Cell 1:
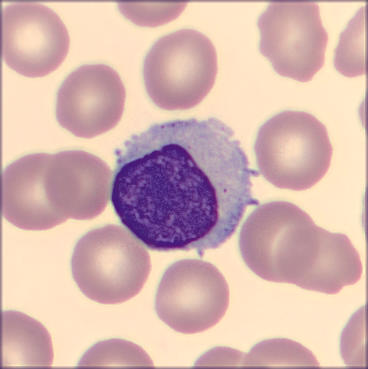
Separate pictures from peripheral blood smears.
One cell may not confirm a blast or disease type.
Hyperbasophilic/activated lymphocyte.
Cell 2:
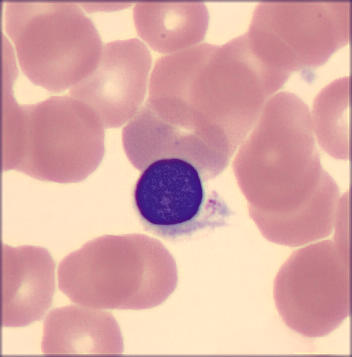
Erythroblast.
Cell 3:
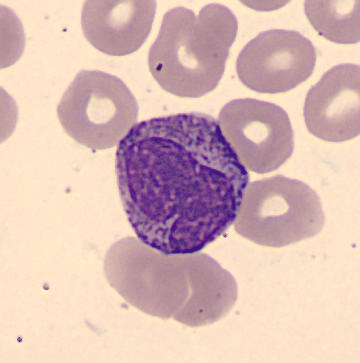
Metamyelocyte.